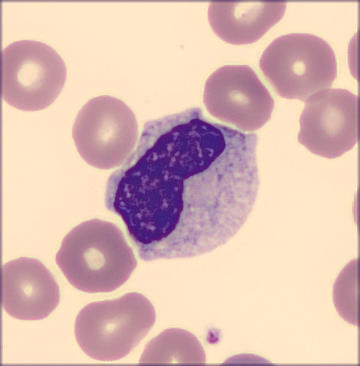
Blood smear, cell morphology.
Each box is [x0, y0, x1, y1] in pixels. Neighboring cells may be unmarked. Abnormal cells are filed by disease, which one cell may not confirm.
Metamyelocyte: [105, 107, 261, 261]